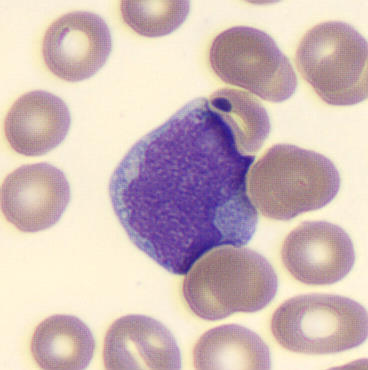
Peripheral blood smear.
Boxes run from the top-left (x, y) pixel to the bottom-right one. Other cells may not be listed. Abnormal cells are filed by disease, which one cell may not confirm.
Myeloblast: (104, 94) to (262, 279)